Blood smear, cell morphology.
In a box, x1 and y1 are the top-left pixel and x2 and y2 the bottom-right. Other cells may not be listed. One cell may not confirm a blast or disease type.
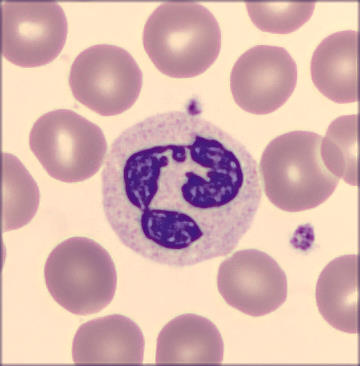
x1=100 y1=109 x2=260 y2=267: neutrophil